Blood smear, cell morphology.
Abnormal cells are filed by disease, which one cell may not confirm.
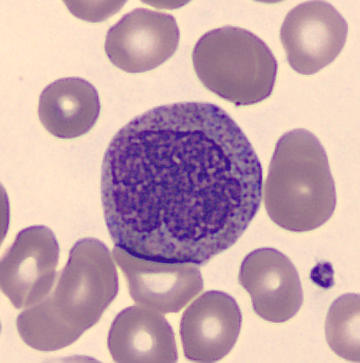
Promyelocyte.